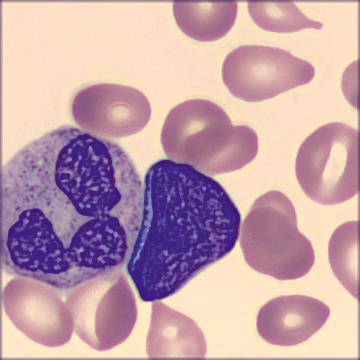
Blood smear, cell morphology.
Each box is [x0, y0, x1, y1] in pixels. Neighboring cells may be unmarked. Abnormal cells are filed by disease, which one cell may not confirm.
[126, 156, 241, 300]: undifferentiated blast